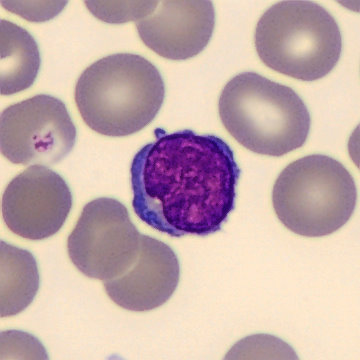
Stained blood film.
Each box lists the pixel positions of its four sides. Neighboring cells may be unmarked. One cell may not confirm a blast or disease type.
Lymphocyte: left=128, top=125, right=241, bottom=239